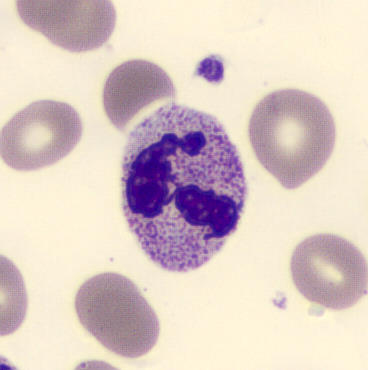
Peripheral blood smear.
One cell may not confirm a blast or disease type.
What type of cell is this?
The cell is a neutrophil.